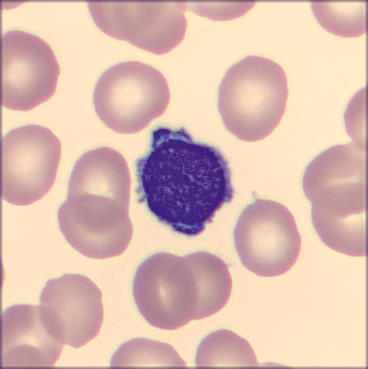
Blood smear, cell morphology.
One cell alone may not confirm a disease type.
Classified as a lymphocyte.